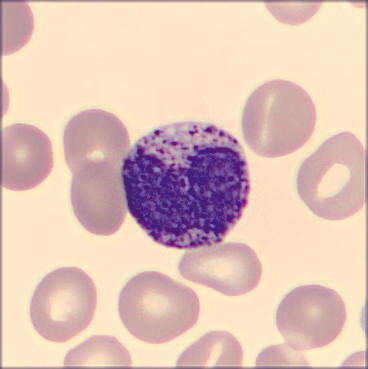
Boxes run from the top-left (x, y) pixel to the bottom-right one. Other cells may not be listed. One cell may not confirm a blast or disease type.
Peripheral blood smear.
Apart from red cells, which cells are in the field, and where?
Basophil: (120, 119) to (253, 251)